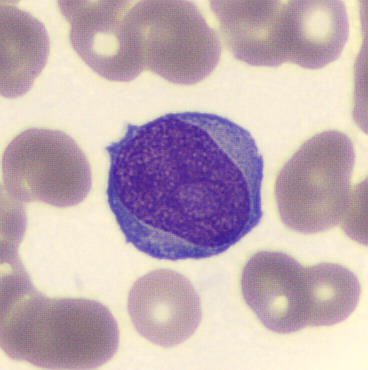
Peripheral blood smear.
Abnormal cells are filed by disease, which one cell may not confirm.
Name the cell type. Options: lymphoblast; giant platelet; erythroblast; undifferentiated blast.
The cell is an undifferentiated blast.